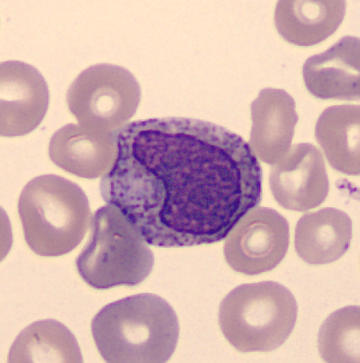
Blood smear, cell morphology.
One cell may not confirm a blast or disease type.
Classified as a myelocyte.